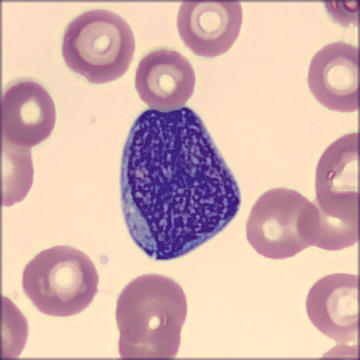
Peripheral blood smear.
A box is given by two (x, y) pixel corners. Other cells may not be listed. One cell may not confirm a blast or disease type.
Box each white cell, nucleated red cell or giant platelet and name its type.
Undifferentiated blast: (117, 103)-(242, 262)
Undifferentiated blast: (319, 0)-(356, 29)